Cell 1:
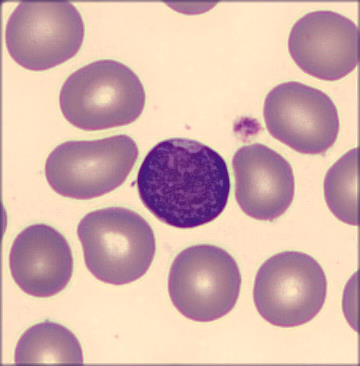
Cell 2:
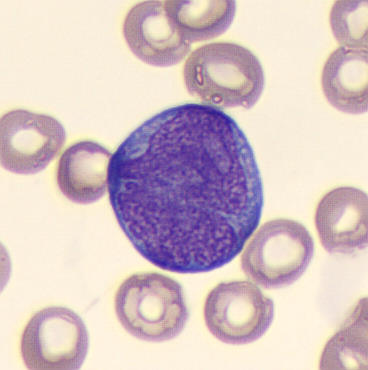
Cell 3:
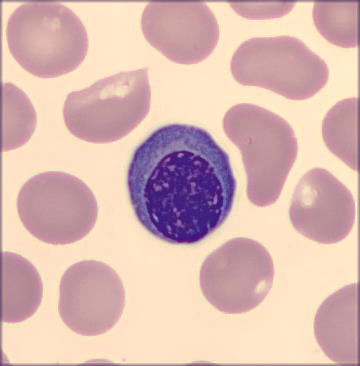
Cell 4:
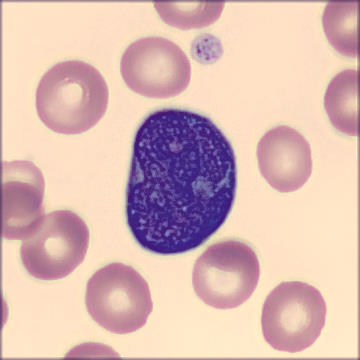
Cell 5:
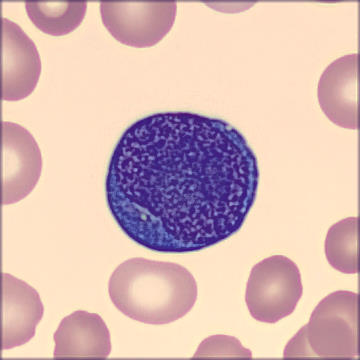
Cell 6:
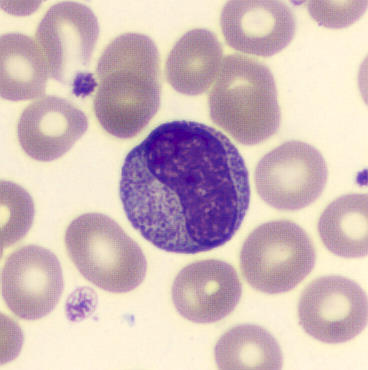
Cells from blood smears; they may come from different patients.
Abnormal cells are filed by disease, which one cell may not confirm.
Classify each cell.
Cell 1: follicular lymphoma cell
Cell 2: acute promyelocytic leukemia (AML-M3) cell
Cell 3: erythroblast
Cell 4: acute promyelocytic leukemia (AML-M3) cell
Cell 5: lymphoblast
Cell 6: metamyelocyte